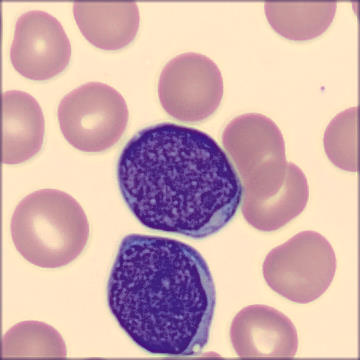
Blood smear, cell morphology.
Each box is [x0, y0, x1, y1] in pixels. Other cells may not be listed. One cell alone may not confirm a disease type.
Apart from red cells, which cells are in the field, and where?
Undifferentiated blast: [105, 232, 217, 355]
Undifferentiated blast: [116, 120, 241, 241]